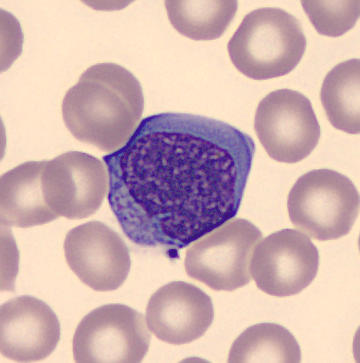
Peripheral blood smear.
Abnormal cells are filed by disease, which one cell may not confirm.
This is a hyperbasophilic/activated lymphocyte.